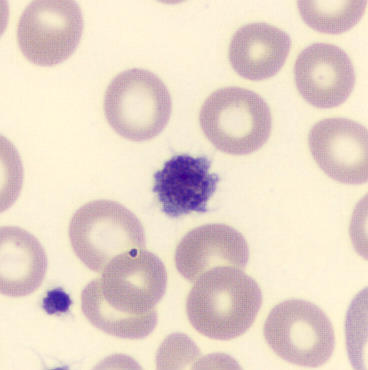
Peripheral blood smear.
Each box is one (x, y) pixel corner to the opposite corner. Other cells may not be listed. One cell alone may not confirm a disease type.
Giant platelet: (150, 153) to (220, 220)